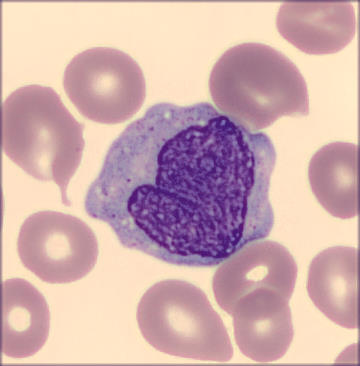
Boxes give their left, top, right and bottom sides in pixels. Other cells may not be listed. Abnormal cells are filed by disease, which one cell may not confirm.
Microscope photo of a blood film.
Monocyte: left=83, top=99, right=278, bottom=270